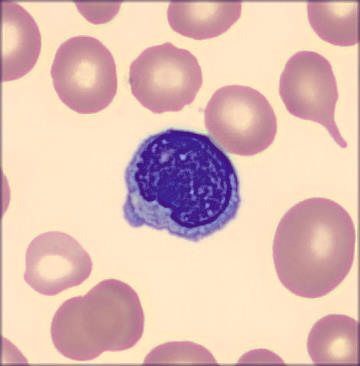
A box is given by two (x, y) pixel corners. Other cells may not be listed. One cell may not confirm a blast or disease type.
Microscope photo of a blood film.
(121, 125)-(242, 243): lymphocyte